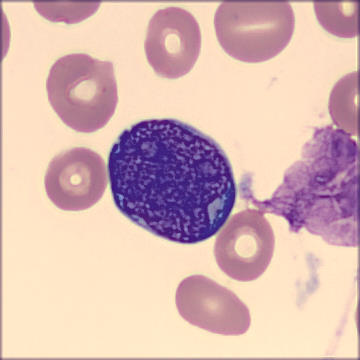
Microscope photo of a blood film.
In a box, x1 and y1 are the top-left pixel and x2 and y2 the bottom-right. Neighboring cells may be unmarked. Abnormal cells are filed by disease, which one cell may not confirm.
Lymphoblast: x1=105 y1=115 x2=238 y2=246